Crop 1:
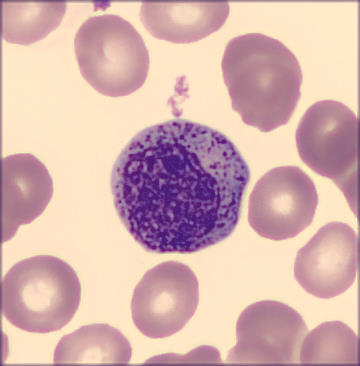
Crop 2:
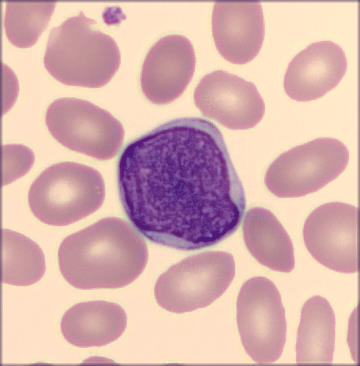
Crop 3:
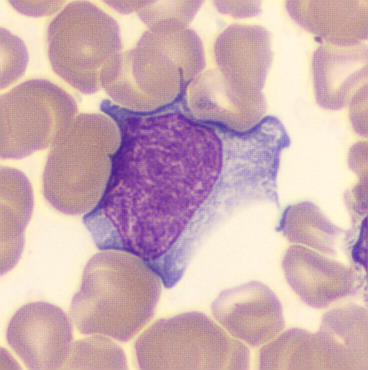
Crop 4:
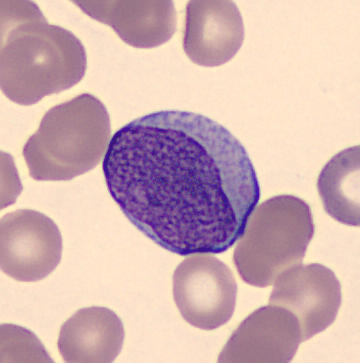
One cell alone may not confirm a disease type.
Separate pictures from peripheral blood smears.
Crop 1: promyelocyte
Crop 2: lymphoblast
Crop 3: hyperbasophilic/activated lymphocyte
Crop 4: myeloblast